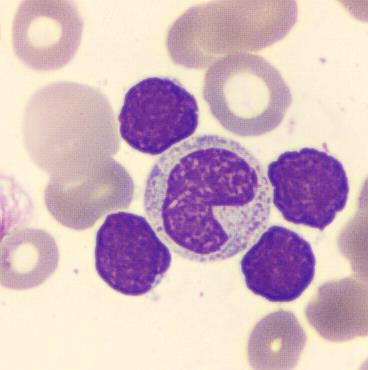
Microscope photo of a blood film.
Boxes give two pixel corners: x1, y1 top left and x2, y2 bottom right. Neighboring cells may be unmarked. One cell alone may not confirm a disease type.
4 cells are marked: follicular lymphoma cell (3) and lysed cell (1).
x1=91 y1=210 x2=172 y2=296: follicular lymphoma cell
x1=117 y1=74 x2=199 y2=154: follicular lymphoma cell
x1=217 y1=228 x2=324 y2=286: lysed cell
x1=266 y1=146 x2=349 y2=230: follicular lymphoma cell